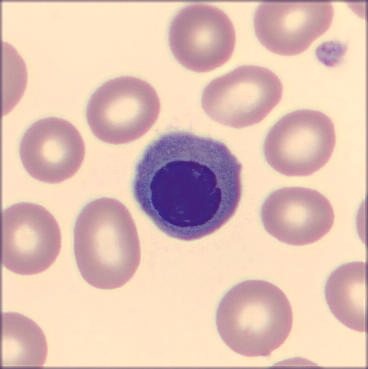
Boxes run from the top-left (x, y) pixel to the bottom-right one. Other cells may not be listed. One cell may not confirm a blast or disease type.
Microscope photo of a blood film.
(131, 128) to (243, 241): erythroblast